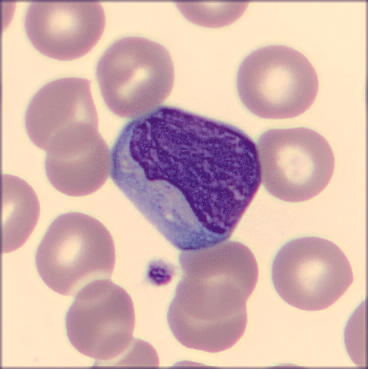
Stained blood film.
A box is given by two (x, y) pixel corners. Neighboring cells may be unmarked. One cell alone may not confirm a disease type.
Hyperbasophilic/activated lymphocyte: (109, 103)-(261, 250)